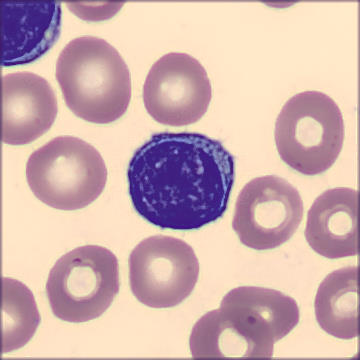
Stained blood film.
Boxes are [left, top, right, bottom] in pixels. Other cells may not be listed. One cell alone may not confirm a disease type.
[125, 129, 236, 232]: lymphocyte